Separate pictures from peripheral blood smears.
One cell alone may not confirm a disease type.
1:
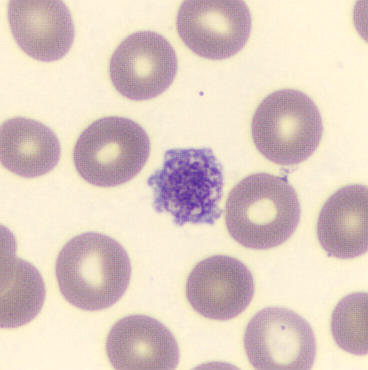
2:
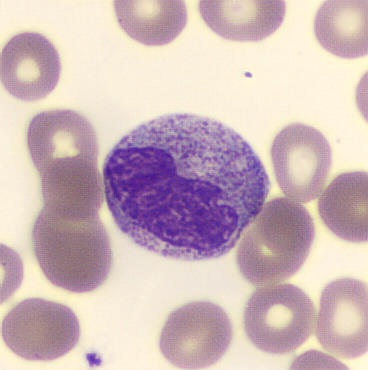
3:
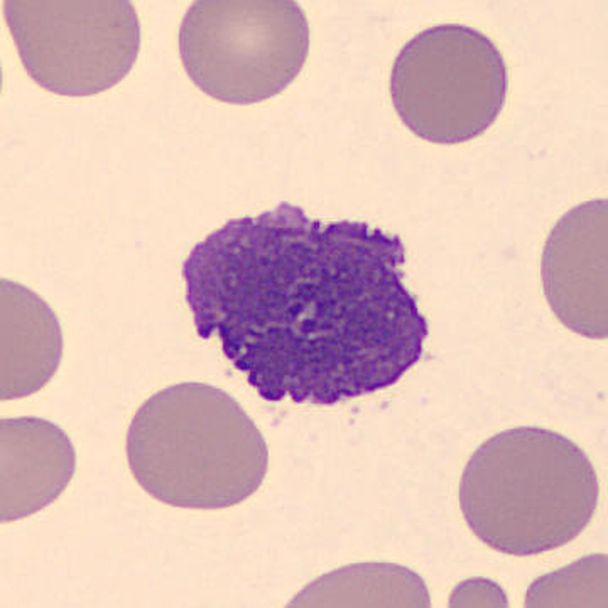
1: giant platelet
2: metamyelocyte
3: lysed cell